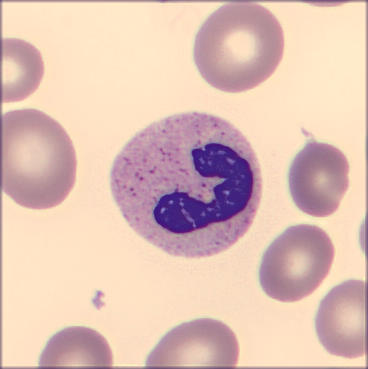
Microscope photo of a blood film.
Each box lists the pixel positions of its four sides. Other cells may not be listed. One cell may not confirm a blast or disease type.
Neutrophil: left=108, top=110, right=263, bottom=261